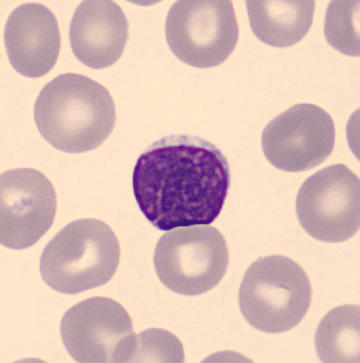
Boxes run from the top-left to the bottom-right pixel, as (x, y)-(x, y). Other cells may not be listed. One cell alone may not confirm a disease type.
Stained blood film.
Follicular lymphoma cell: (130, 132)-(231, 232)